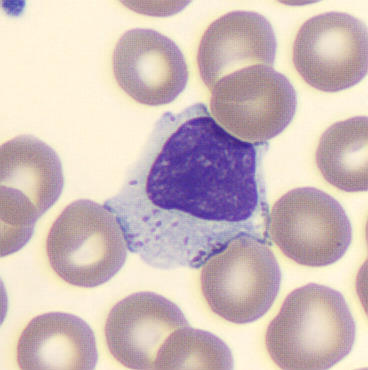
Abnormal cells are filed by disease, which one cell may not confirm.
Peripheral blood smear.
This is a large granular lymphocyte.